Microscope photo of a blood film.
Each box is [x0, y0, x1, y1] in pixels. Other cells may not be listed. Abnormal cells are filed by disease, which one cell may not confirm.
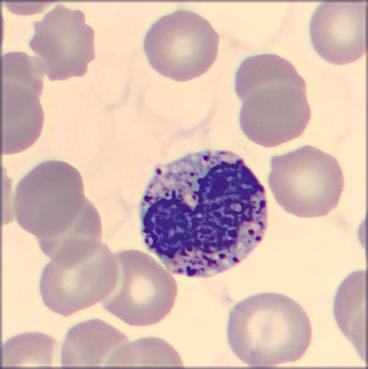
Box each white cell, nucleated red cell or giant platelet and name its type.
Basophil: [137, 145, 269, 279]